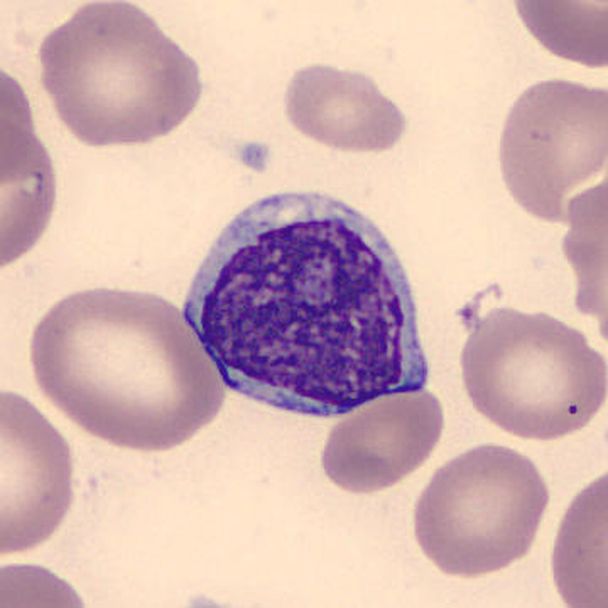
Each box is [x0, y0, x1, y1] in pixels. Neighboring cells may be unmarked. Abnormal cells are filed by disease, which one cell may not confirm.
Stained blood film.
[182, 191, 428, 422]: myeloblast